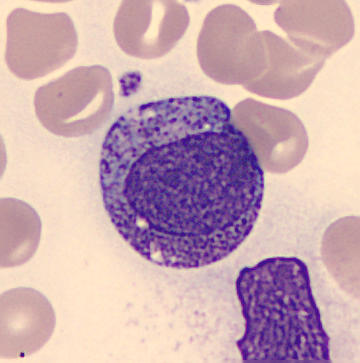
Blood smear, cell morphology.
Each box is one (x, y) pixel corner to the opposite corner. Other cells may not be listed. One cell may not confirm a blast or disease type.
(93, 94) to (268, 271): promyelocyte